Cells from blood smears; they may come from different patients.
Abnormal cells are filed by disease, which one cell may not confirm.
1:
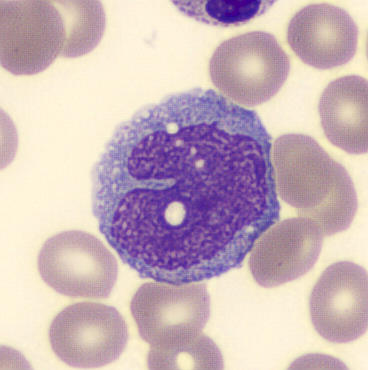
Monocyte.
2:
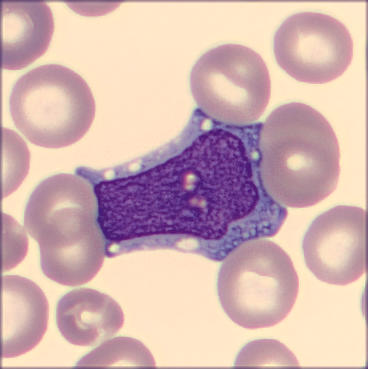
Lymphoblast.
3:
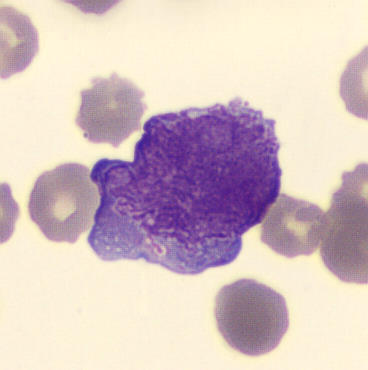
Acute promyelocytic leukemia (AML-M3) cell.
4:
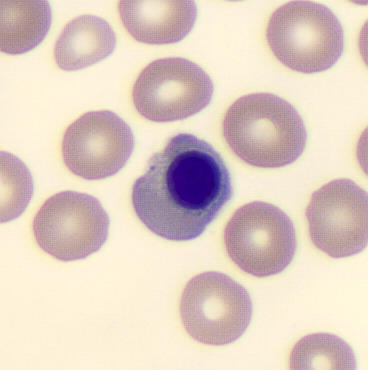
Erythroblast.